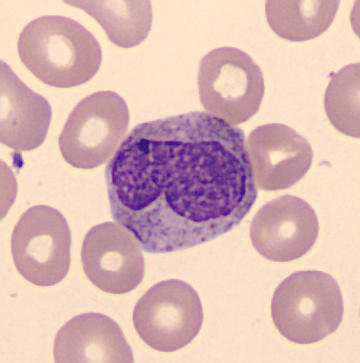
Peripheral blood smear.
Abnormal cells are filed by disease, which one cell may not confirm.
This is a metamyelocyte.